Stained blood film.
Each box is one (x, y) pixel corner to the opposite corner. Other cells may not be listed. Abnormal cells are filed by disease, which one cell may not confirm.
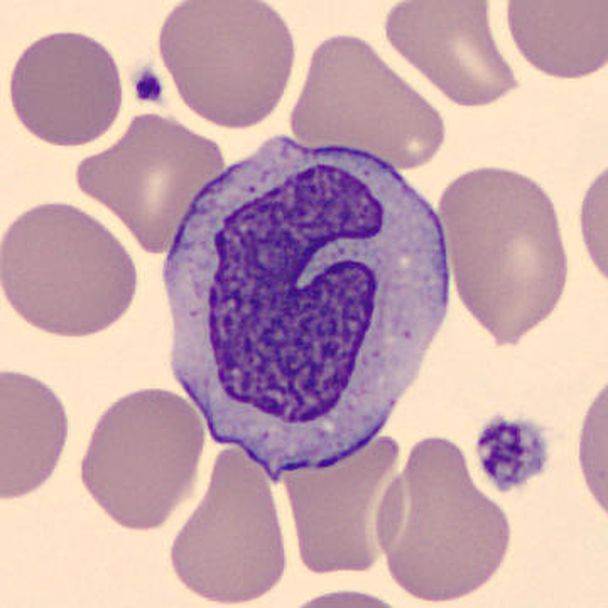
Monocyte: (165, 135) to (447, 480)